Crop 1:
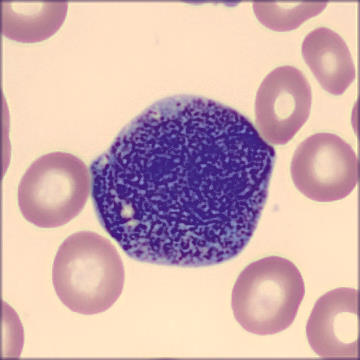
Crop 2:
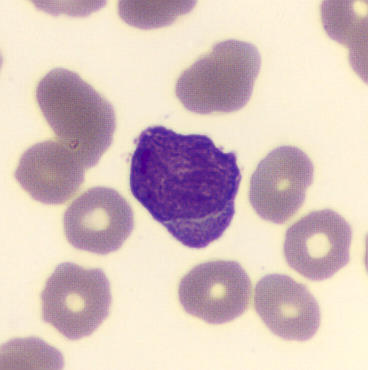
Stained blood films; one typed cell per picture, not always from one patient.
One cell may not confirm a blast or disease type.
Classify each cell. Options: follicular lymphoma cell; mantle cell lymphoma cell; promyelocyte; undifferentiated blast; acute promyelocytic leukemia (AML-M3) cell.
Crop 1: promyelocyte
Crop 2: acute promyelocytic leukemia (AML-M3) cell